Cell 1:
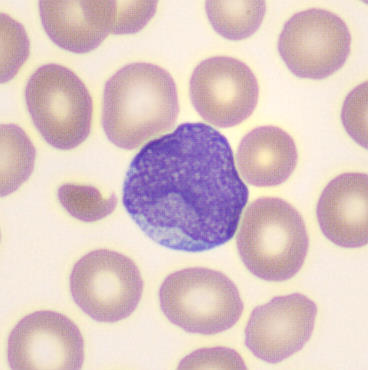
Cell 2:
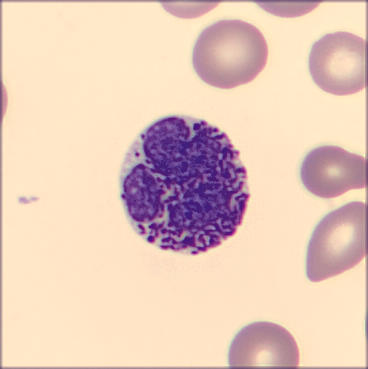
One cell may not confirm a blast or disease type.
Separate pictures from peripheral blood smears.
Cell 1: undifferentiated blast
Cell 2: basophil